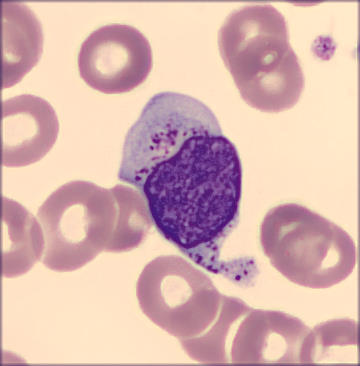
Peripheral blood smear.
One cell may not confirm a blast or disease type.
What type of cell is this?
Large granular lymphocyte.